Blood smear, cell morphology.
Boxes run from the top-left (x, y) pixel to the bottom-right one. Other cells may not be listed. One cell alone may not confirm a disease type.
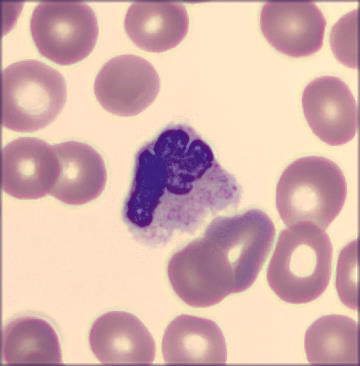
(120, 122) to (240, 247): neutrophil